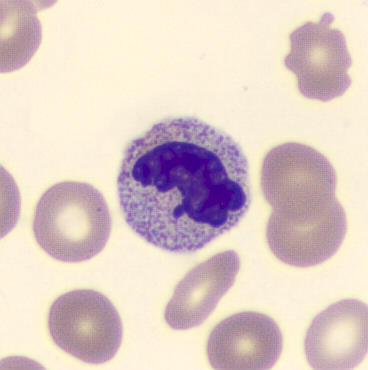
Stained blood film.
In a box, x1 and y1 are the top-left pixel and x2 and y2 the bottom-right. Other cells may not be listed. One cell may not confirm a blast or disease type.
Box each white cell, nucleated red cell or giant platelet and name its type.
Neutrophil: x1=113 y1=114 x2=253 y2=256